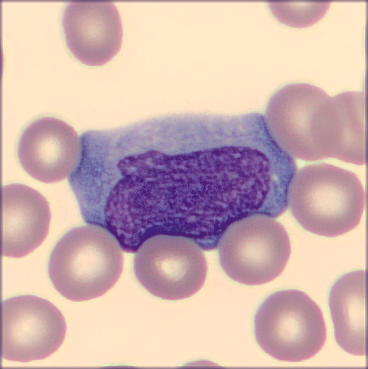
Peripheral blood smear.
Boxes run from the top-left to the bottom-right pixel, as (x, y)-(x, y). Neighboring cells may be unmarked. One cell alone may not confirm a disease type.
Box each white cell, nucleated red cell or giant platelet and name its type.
Hyperbasophilic/activated lymphocyte: (66, 108)-(298, 256)